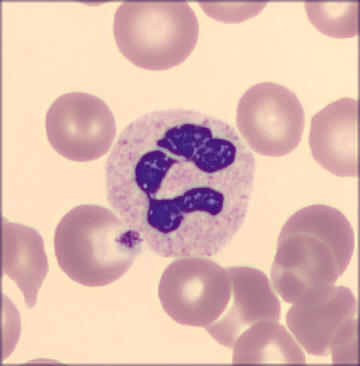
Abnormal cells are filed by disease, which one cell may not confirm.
Peripheral blood smear.
Classified as a neutrophil.